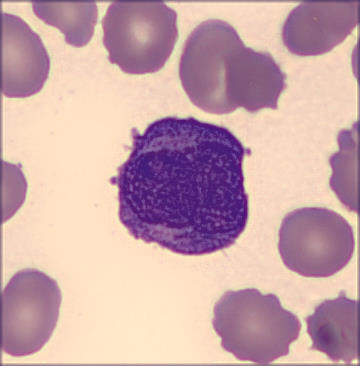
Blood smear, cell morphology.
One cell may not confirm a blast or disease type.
Cell type: acute promyelocytic leukemia (AML-M3) cell.